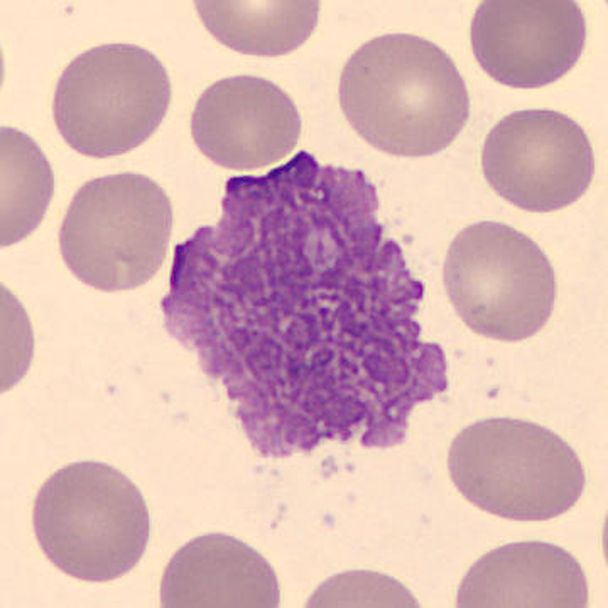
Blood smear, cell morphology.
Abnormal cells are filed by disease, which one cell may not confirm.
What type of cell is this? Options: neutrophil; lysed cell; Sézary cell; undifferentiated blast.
The cell is a lysed cell.